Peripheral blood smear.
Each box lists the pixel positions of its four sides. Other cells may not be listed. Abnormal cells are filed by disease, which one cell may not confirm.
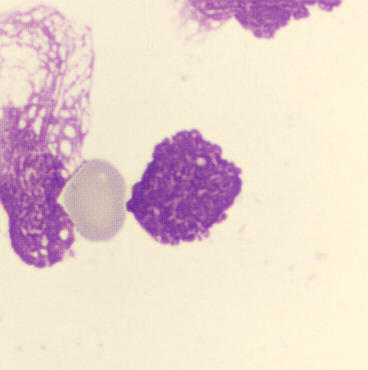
left=7, top=3, right=92, bottom=279: lysed cell
left=127, top=126, right=244, bottom=248: lysed cell